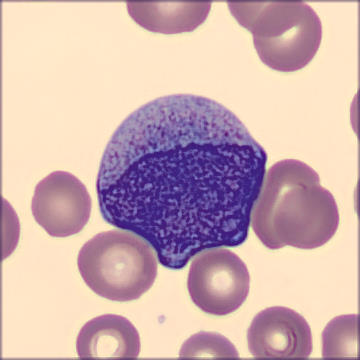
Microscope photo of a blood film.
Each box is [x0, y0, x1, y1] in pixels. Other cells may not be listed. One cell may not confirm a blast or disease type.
Acute promyelocytic leukemia (AML-M3) cell: [93, 93, 268, 270]